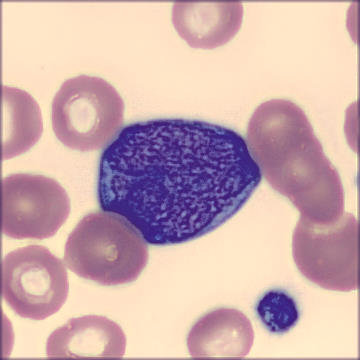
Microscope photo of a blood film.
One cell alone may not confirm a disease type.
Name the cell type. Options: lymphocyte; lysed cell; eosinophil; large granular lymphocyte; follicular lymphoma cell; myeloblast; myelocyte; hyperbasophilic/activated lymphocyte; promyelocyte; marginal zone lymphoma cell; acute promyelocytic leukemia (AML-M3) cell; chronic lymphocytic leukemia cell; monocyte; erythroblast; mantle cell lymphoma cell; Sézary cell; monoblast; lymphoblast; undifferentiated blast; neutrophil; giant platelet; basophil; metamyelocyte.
The cell is an undifferentiated blast.